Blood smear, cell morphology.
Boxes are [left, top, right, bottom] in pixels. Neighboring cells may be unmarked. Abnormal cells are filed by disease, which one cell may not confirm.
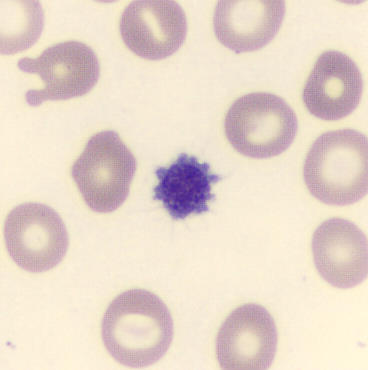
Giant platelet: [149, 152, 219, 221]